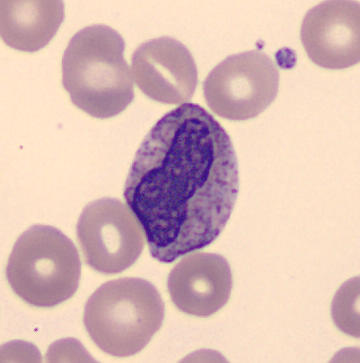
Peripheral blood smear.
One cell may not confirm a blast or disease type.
The cell is a metamyelocyte.